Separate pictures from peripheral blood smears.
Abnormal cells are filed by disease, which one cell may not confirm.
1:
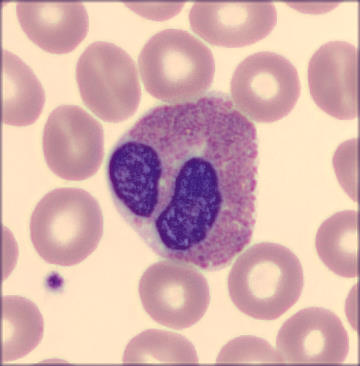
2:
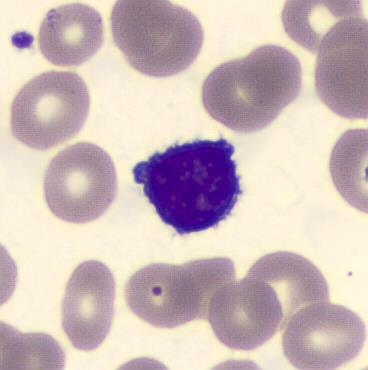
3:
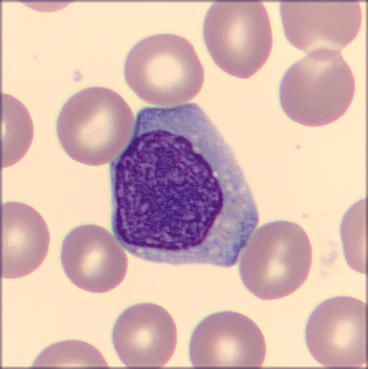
1: eosinophil
2: lymphocyte
3: hyperbasophilic/activated lymphocyte